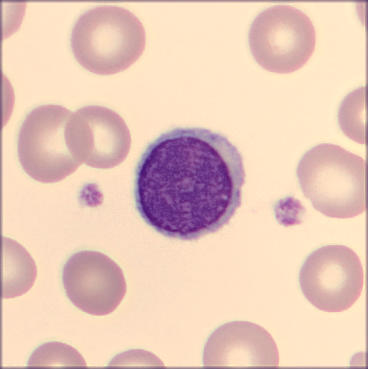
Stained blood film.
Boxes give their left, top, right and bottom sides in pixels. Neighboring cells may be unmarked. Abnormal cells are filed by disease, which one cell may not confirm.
Marginal zone lymphoma cell: left=131, top=123, right=245, bottom=240